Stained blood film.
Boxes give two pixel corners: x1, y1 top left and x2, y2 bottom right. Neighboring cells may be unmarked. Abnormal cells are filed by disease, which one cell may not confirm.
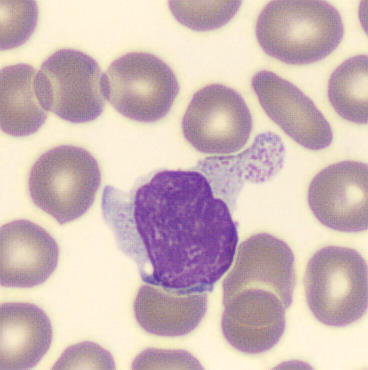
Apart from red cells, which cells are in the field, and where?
Large granular lymphocyte: x1=102 y1=162 x2=244 y2=298